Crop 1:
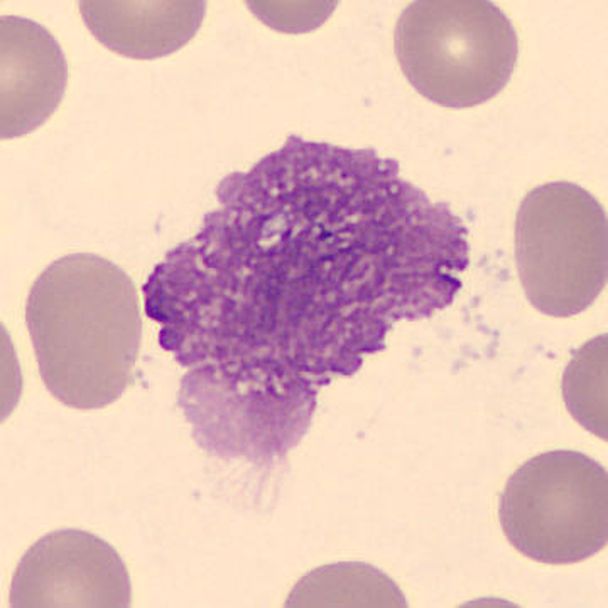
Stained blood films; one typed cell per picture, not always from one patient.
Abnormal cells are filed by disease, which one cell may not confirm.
Lysed cell.
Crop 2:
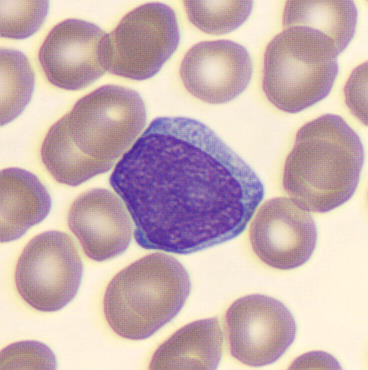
Lymphoblast.
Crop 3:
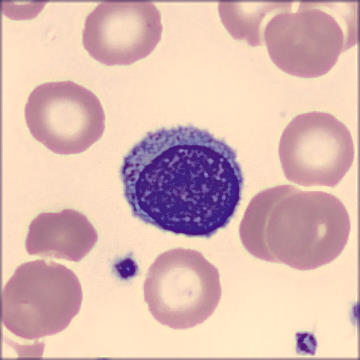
Large granular lymphocyte.